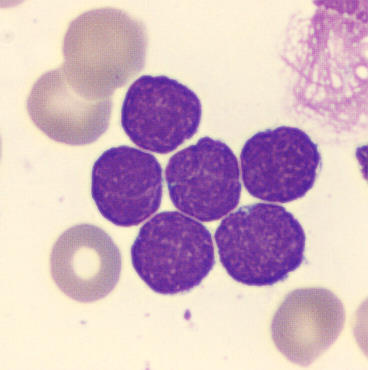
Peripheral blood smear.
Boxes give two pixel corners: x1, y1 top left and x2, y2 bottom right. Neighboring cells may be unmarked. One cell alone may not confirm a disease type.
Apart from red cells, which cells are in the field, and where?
6 cells are marked: follicular lymphoma cell (6).
Follicular lymphoma cell: x1=93 y1=142 x2=154 y2=209
Follicular lymphoma cell: x1=119 y1=73 x2=203 y2=153
Follicular lymphoma cell: x1=128 y1=206 x2=213 y2=283
Follicular lymphoma cell: x1=166 y1=145 x2=217 y2=208
Follicular lymphoma cell: x1=214 y1=201 x2=308 y2=288
Follicular lymphoma cell: x1=239 y1=120 x2=323 y2=204